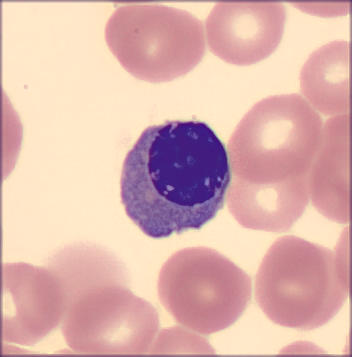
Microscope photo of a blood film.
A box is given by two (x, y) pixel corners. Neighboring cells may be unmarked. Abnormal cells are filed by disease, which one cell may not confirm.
Erythroblast: (120, 117)-(231, 238)